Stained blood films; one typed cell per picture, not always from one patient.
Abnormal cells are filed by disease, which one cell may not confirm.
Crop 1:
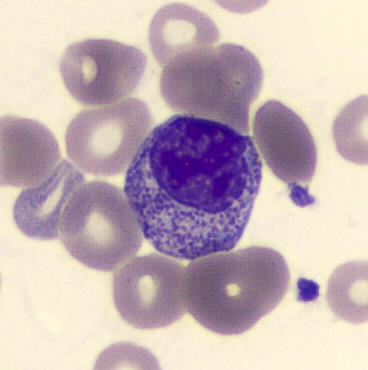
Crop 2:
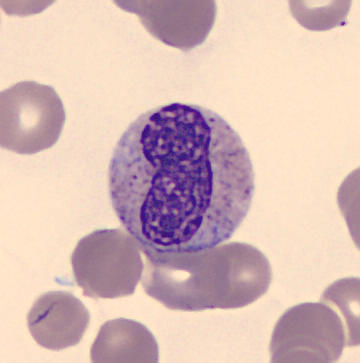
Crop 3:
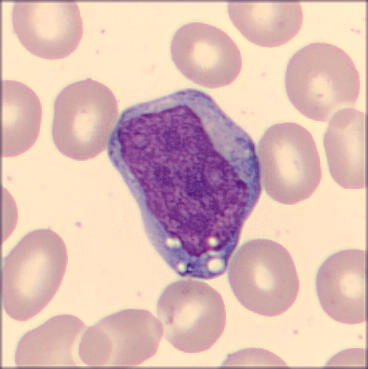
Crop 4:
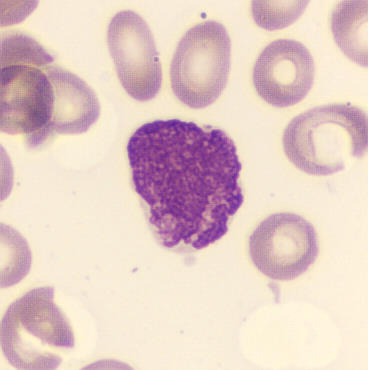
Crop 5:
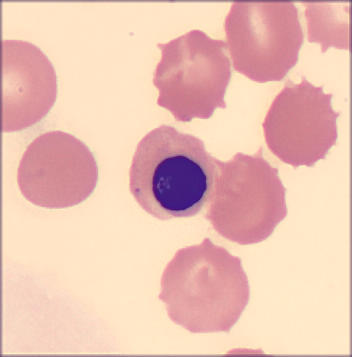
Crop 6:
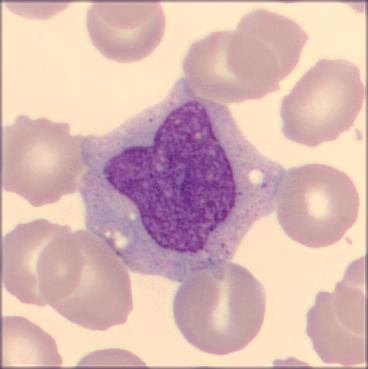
Crop 1: myelocyte
Crop 2: metamyelocyte
Crop 3: hyperbasophilic/activated lymphocyte
Crop 4: lymphoblast
Crop 5: erythroblast
Crop 6: monocyte